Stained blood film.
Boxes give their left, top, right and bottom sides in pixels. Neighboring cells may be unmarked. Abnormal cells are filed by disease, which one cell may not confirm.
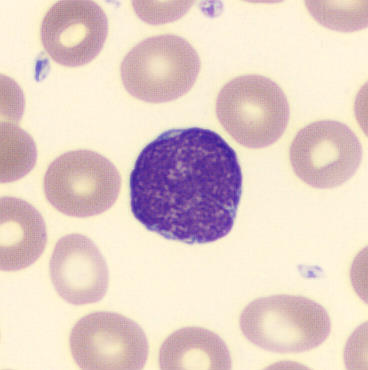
Mantle cell lymphoma cell: left=127, top=123, right=245, bottom=247